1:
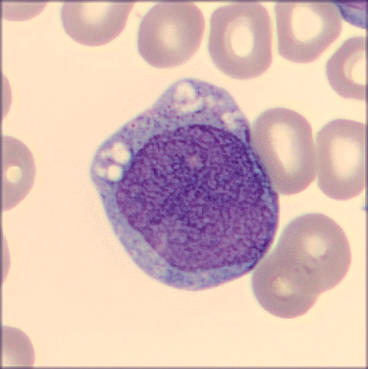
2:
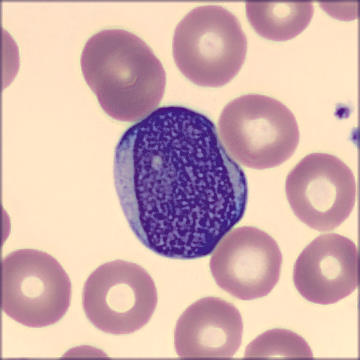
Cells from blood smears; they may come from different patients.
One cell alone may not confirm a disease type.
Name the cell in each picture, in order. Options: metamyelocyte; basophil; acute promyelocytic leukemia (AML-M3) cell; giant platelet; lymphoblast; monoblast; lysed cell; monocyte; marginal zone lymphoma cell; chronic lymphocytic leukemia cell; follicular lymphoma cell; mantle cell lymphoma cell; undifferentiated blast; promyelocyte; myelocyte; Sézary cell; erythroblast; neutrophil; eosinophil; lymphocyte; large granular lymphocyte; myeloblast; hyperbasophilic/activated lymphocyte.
1: monoblast
2: myeloblast